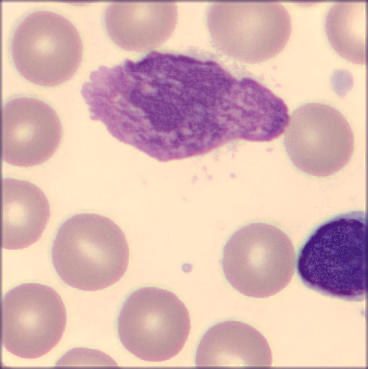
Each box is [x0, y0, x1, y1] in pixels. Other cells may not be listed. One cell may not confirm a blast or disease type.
Microscope photo of a blood film.
Lysed cell: [82, 47, 286, 164]